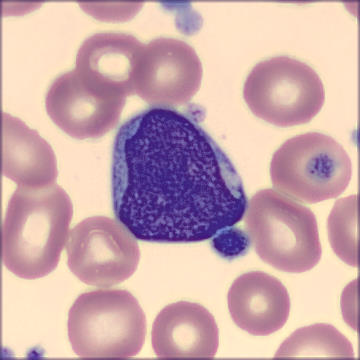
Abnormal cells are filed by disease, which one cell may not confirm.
Microscope photo of a blood film.
The cell is a myeloblast.